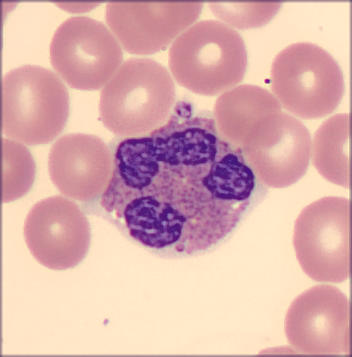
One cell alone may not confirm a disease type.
Peripheral blood smear.
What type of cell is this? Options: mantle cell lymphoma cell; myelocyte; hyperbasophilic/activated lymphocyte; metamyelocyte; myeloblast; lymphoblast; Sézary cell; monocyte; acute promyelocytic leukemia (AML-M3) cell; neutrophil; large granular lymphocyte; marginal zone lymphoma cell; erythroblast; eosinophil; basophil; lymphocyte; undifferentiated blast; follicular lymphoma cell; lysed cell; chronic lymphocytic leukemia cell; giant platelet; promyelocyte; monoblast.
Eosinophil.